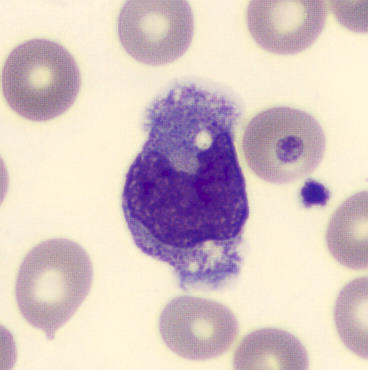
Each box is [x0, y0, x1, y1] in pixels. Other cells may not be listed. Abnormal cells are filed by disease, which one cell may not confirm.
Microscope photo of a blood film.
[116, 78, 254, 296]: monocyte